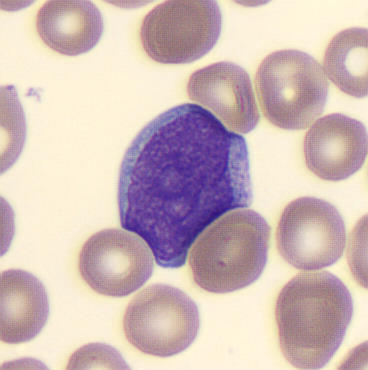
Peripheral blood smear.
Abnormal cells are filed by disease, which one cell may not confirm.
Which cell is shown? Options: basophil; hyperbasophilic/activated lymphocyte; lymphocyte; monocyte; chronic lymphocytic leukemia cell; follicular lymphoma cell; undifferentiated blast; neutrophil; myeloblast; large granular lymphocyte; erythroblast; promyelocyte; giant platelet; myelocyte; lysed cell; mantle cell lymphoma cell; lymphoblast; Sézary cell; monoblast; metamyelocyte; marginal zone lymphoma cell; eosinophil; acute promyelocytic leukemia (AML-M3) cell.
This is a myeloblast.